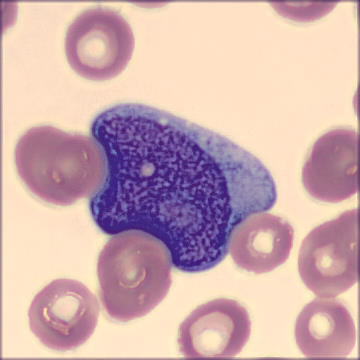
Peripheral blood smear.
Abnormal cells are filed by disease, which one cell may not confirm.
The cell is an undifferentiated blast.